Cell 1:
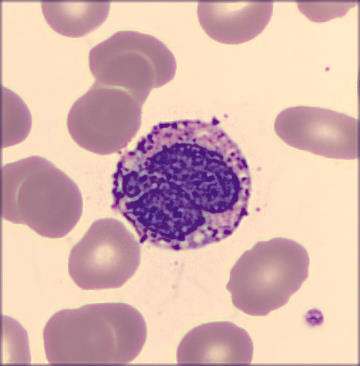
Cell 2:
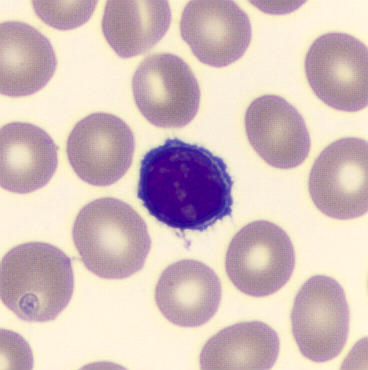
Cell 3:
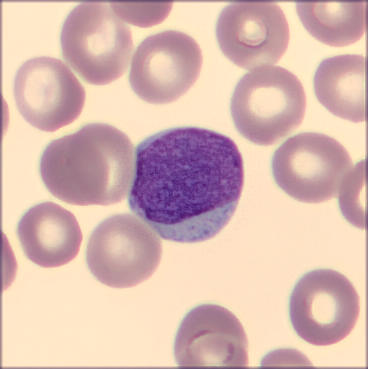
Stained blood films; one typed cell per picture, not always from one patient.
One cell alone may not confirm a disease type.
Cell 1: basophil
Cell 2: lymphocyte
Cell 3: undifferentiated blast